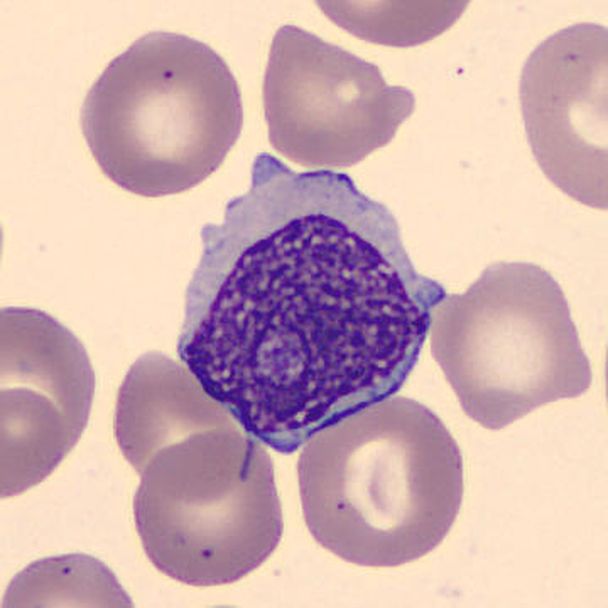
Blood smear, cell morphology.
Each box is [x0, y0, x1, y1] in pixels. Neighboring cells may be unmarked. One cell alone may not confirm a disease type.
Myeloblast: [174, 155, 439, 455]